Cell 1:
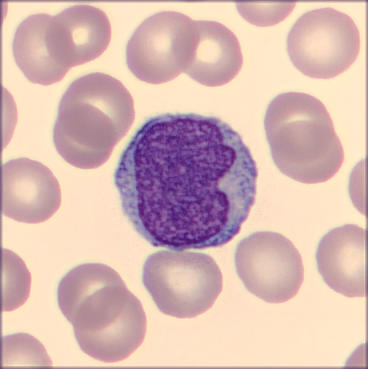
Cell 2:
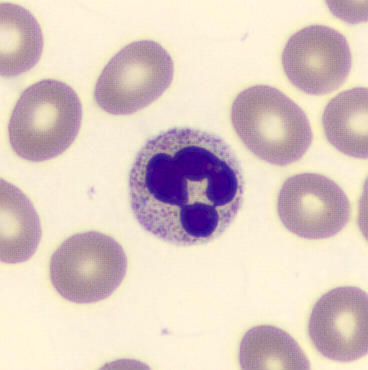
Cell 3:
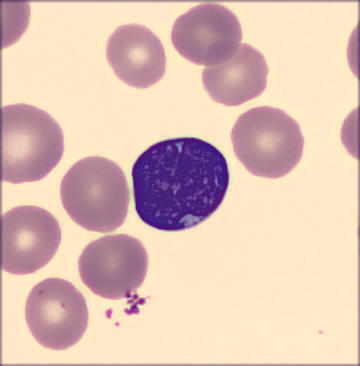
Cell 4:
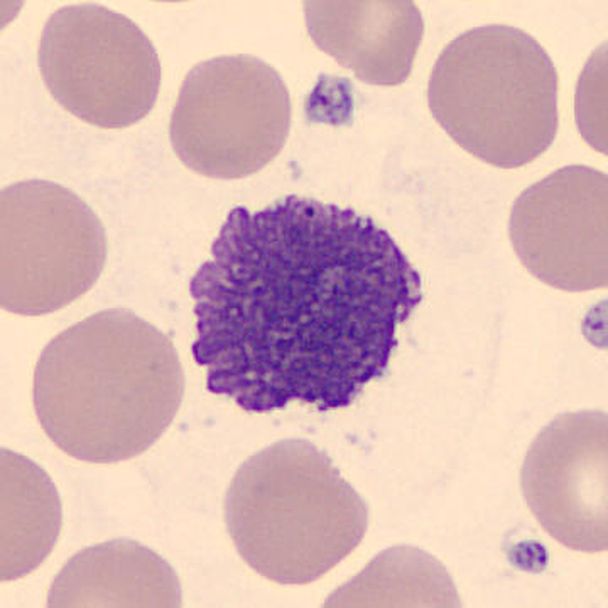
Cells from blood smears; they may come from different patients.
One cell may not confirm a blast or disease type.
Cell 1: monocyte
Cell 2: neutrophil
Cell 3: follicular lymphoma cell
Cell 4: lysed cell